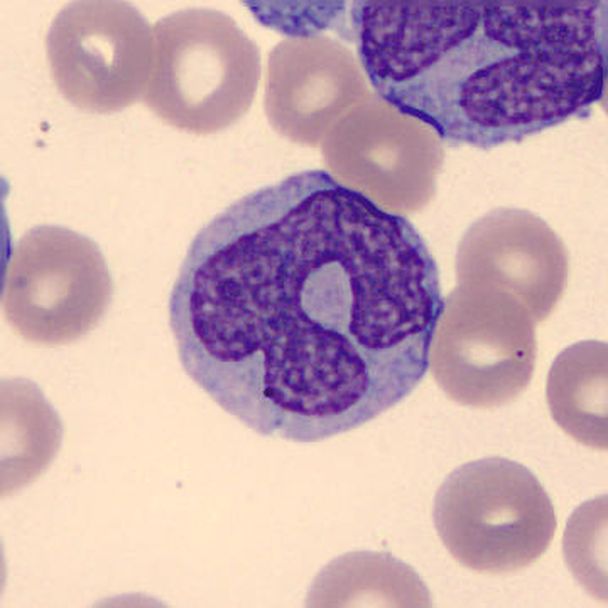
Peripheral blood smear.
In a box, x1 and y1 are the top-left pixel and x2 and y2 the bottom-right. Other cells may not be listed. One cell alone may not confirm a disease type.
x1=166 y1=168 x2=448 y2=447: monoblast